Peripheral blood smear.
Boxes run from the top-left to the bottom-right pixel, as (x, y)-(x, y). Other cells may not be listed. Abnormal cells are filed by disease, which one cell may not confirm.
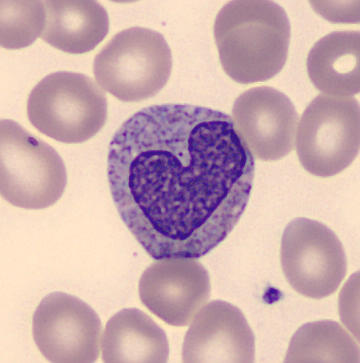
Metamyelocyte: (105, 100)-(254, 260)